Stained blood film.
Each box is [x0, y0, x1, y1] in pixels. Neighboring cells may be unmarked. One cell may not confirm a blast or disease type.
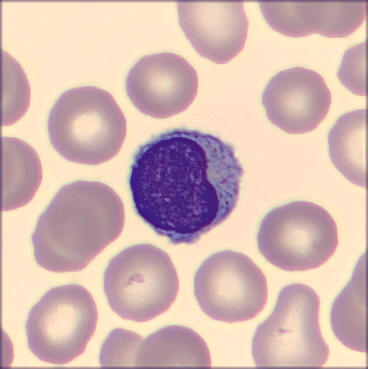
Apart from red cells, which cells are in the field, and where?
Large granular lymphocyte: [127, 125, 243, 245]